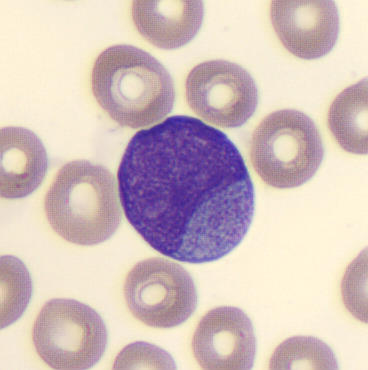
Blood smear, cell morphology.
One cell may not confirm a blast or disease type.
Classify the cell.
Myeloblast.